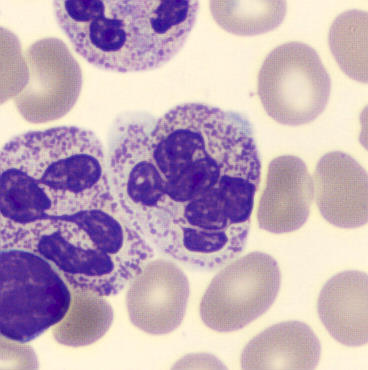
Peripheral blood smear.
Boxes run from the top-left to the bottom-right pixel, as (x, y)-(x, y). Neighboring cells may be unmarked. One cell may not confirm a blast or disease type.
Neutrophil: (111, 100)-(264, 272)